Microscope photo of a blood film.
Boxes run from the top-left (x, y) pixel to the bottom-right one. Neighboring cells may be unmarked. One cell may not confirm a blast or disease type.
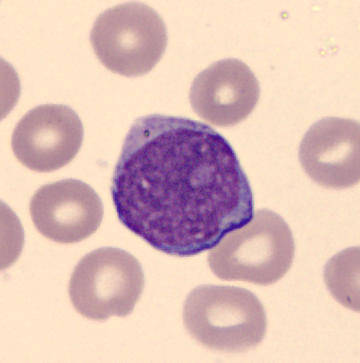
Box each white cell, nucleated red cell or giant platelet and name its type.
Lymphoblast: (108, 113) to (254, 258)